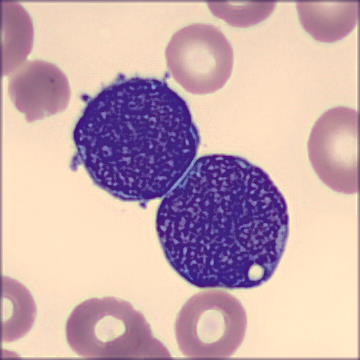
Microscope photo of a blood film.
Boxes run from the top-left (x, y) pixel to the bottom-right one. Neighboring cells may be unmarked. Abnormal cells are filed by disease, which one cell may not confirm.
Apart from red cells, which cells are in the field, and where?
Undifferentiated blast: (69, 72) to (202, 204)
Undifferentiated blast: (154, 151) to (292, 291)